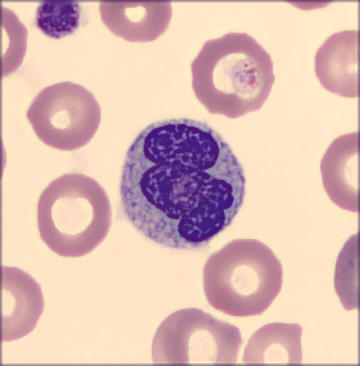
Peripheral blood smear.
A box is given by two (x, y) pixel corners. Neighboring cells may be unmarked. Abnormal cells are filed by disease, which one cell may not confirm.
Monocyte: (118, 116)-(248, 253)